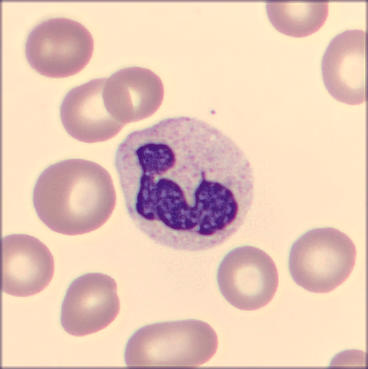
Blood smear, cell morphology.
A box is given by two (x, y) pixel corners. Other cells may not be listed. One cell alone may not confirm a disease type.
Neutrophil: (113, 116)-(254, 254)